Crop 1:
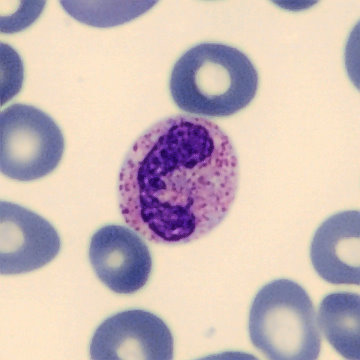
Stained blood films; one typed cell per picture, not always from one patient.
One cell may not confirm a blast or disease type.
Neutrophil.
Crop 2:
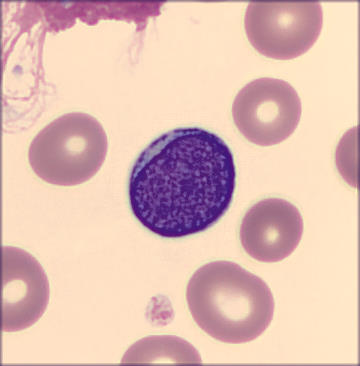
Lymphoblast.